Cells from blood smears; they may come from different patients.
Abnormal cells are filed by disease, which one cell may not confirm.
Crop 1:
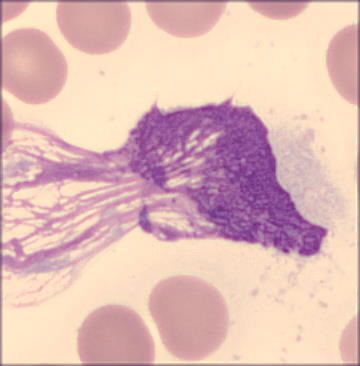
Lysed cell.
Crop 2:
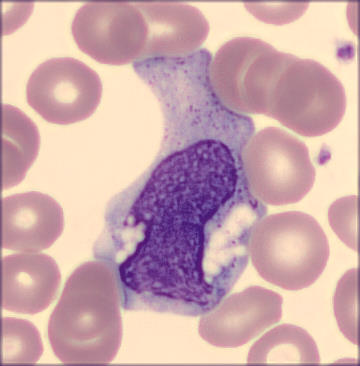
Monocyte.